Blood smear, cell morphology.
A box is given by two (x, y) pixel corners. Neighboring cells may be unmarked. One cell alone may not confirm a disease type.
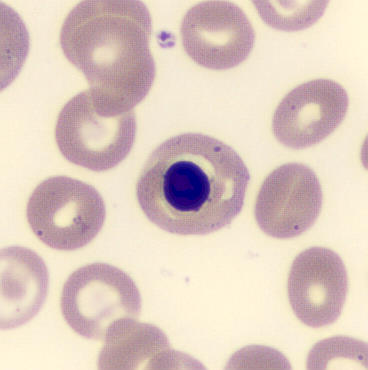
(134, 129)-(251, 238): erythroblast